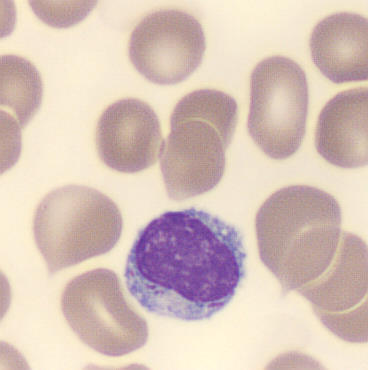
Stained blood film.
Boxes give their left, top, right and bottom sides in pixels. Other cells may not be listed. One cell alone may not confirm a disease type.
Large granular lymphocyte: left=123, top=204, right=249, bottom=324